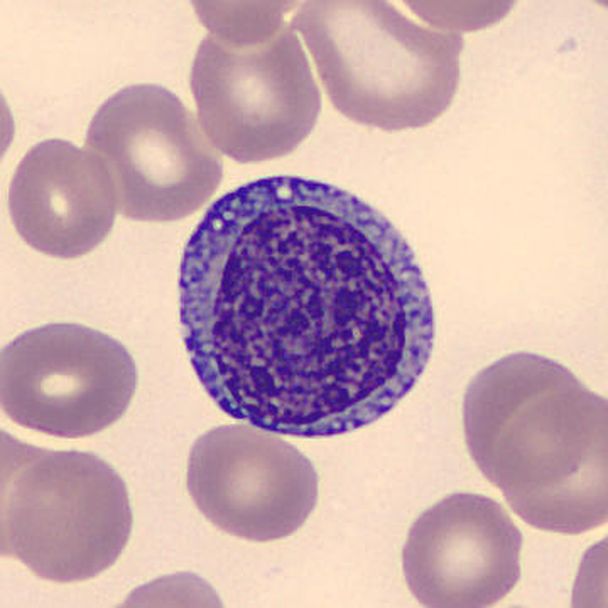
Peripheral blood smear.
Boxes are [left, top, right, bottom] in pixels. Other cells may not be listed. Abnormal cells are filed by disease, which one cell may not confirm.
Monoblast: [174, 173, 440, 440]